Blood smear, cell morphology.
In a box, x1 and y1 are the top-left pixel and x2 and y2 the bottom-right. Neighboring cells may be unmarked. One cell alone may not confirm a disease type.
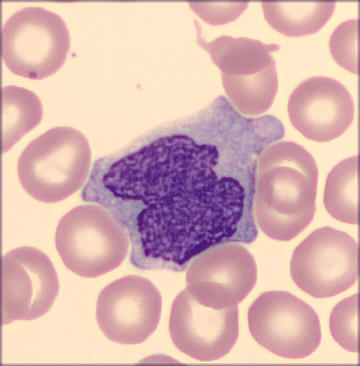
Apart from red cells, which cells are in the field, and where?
Monocyte: x1=81 y1=100 x2=276 y2=274